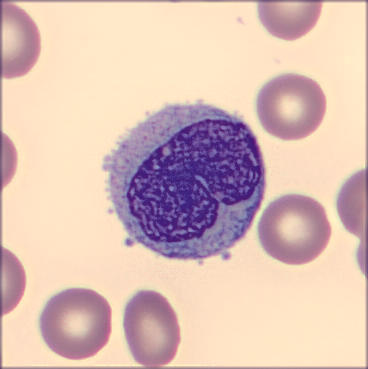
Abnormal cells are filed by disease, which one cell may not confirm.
Stained blood film.
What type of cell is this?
This is a monocyte.